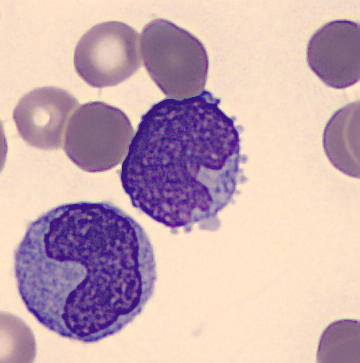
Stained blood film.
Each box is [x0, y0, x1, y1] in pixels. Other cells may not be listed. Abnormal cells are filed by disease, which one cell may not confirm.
Monocyte: [11, 209, 151, 341]
Lymphoblast: [119, 85, 245, 234]